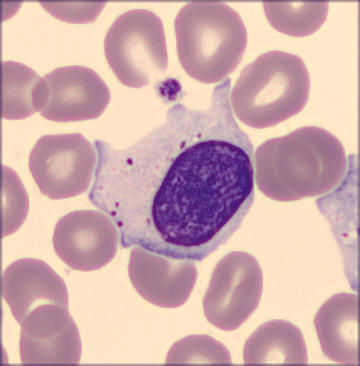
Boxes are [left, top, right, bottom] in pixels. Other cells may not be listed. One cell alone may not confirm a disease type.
Microscope photo of a blood film.
Large granular lymphocyte: [91, 108, 254, 261]